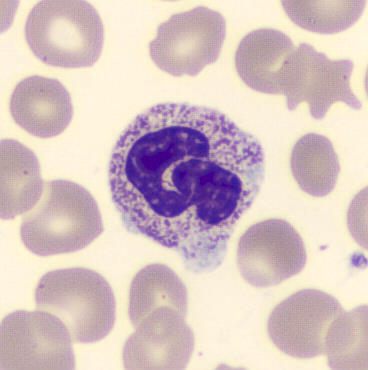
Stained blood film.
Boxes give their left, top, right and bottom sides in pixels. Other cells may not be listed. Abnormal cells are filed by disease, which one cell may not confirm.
Neutrophil: left=104, top=99, right=265, bottom=275